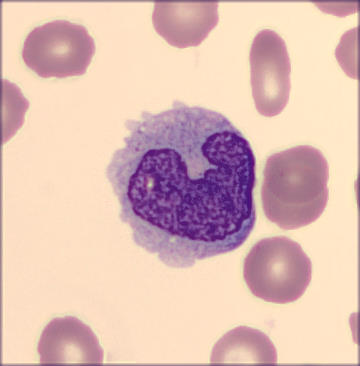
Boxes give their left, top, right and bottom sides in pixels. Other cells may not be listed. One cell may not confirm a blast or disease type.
Microscope photo of a blood film.
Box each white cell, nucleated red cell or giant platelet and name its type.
Monocyte: left=107, top=102, right=258, bottom=268